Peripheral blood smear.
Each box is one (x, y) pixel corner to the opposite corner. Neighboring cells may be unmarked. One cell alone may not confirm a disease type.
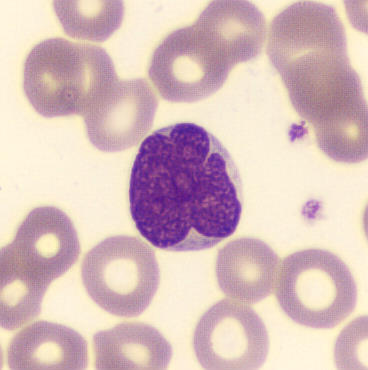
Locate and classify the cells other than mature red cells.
Myeloblast: (125, 120) to (245, 255)